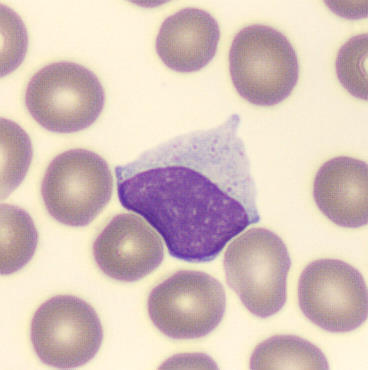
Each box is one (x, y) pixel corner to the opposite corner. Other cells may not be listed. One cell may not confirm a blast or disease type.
Stained blood film.
Large granular lymphocyte: (115, 118) to (260, 263)